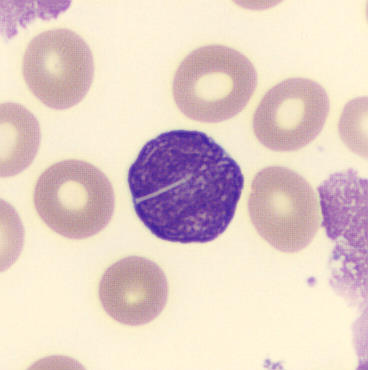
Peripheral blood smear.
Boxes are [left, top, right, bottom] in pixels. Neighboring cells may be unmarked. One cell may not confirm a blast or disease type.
Follicular lymphoma cell: [126, 126, 245, 247]